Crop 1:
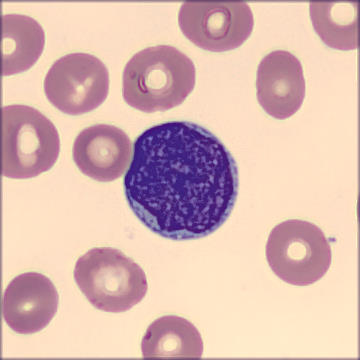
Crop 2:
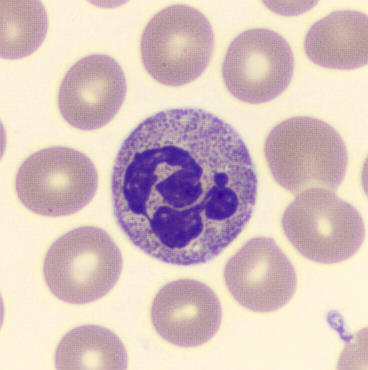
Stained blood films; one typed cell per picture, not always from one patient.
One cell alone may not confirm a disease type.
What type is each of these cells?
Crop 1: lymphoblast
Crop 2: neutrophil